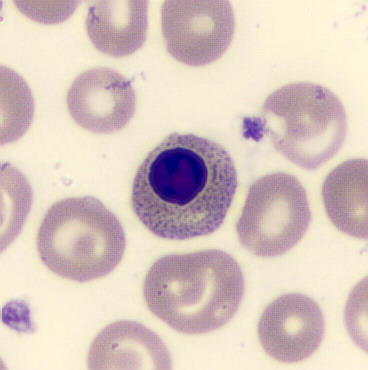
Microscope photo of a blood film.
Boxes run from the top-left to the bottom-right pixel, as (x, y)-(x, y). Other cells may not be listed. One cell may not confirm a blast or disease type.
Erythroblast: (130, 130)-(239, 241)